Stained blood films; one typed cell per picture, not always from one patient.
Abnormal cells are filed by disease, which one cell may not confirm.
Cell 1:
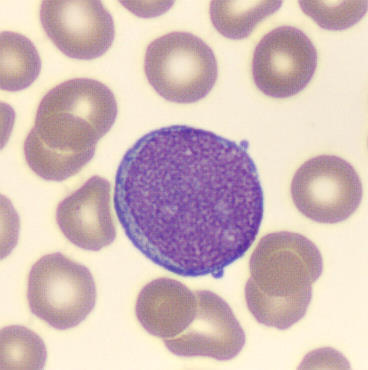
Undifferentiated blast.
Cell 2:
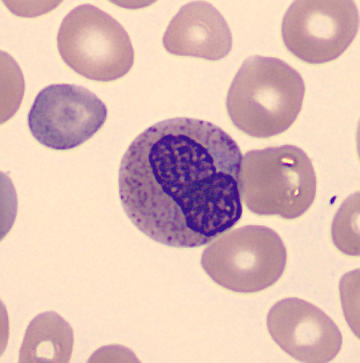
Metamyelocyte.
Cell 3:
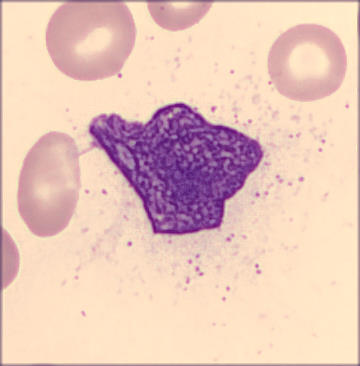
Lysed cell.